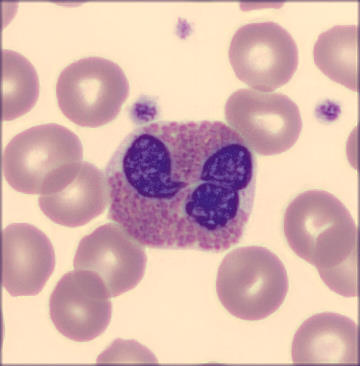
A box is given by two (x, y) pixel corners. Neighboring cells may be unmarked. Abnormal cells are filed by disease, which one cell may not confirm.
Microscope photo of a blood film.
Eosinophil: (102, 117)-(258, 254)